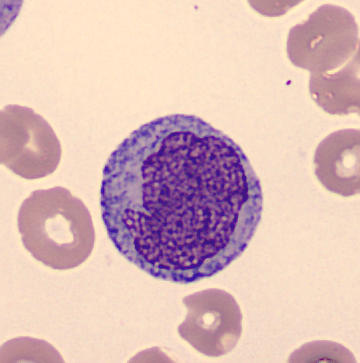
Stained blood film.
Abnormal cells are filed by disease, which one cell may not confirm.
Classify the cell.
Monoblast.